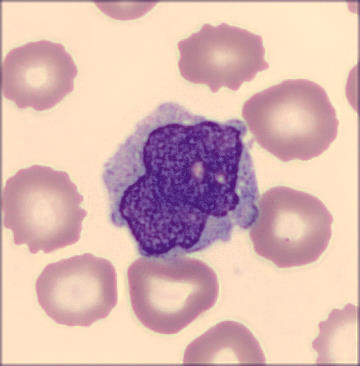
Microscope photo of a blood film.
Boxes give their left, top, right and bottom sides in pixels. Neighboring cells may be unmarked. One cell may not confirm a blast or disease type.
Monocyte: left=101, top=100, right=259, bottom=259